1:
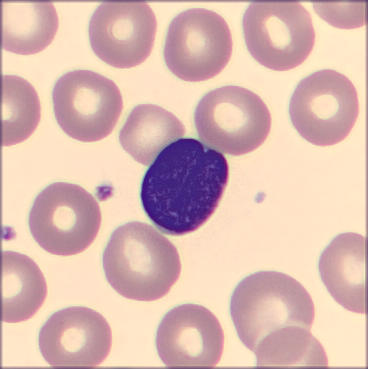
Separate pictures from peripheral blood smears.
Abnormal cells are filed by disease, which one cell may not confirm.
Follicular lymphoma cell.
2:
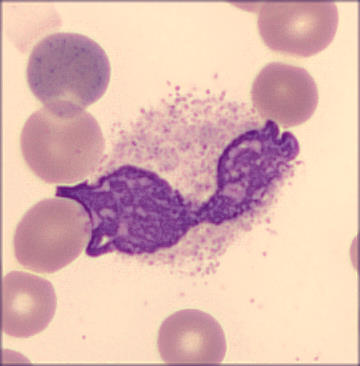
Lysed cell.
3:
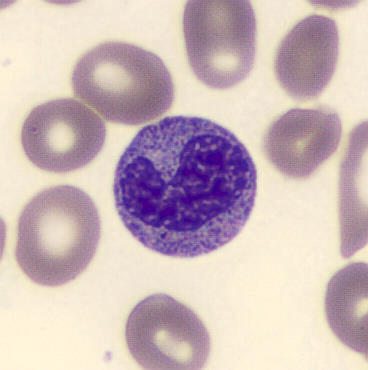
Metamyelocyte.
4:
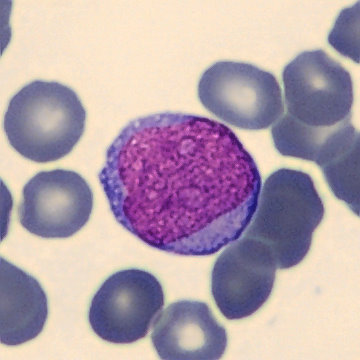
Undifferentiated blast.
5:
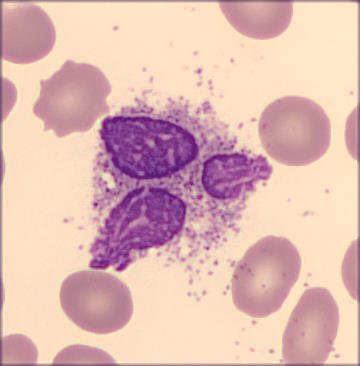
Lysed cell.
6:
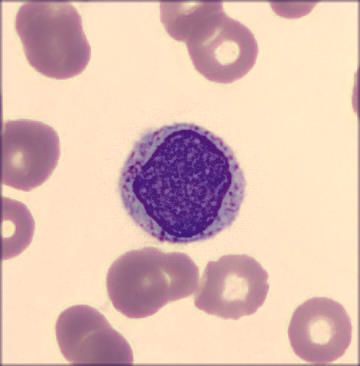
Large granular lymphocyte.
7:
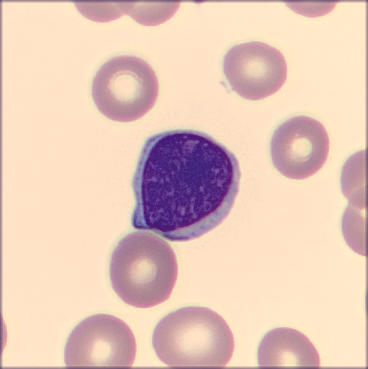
Lymphoblast.
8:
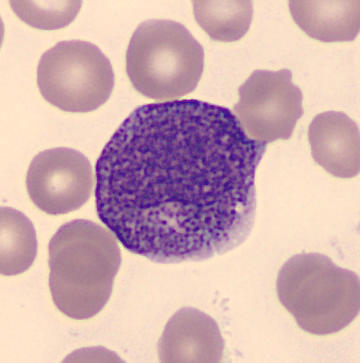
Promyelocyte.